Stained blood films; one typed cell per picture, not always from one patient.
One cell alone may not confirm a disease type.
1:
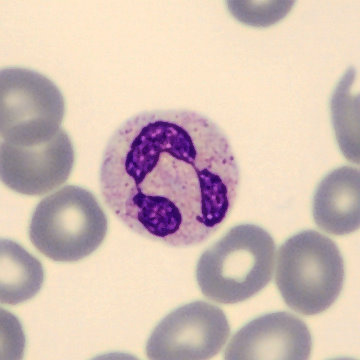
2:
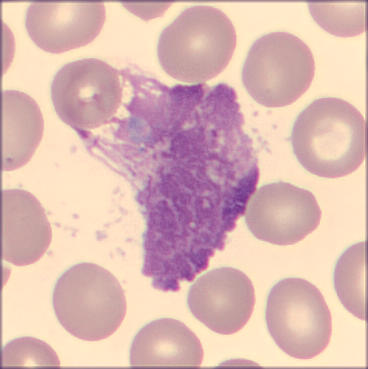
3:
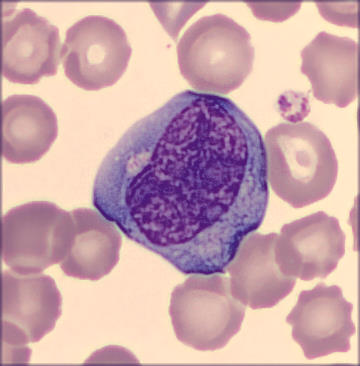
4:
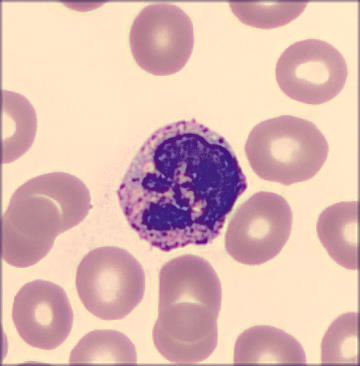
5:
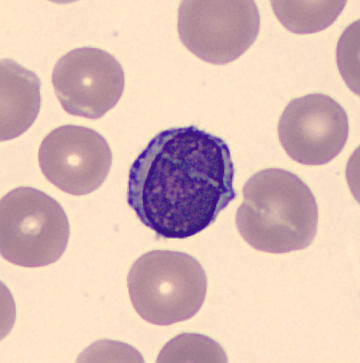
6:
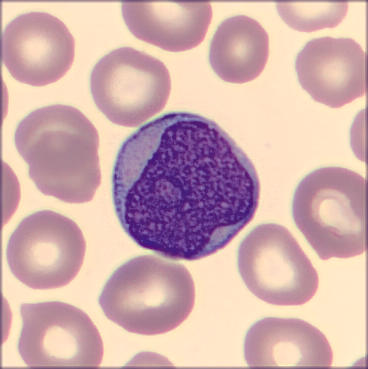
1: neutrophil
2: lysed cell
3: hyperbasophilic/activated lymphocyte
4: basophil
5: chronic lymphocytic leukemia cell
6: myeloblast